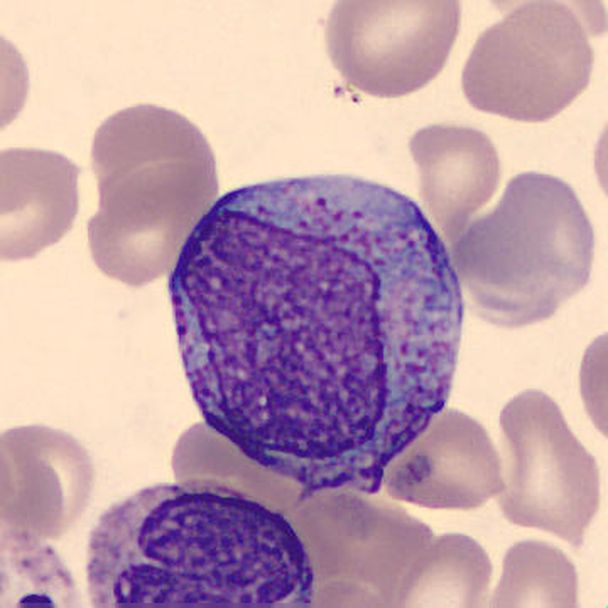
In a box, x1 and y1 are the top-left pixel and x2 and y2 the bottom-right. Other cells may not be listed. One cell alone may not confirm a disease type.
Stained blood film.
x1=168 y1=173 x2=461 y2=492: promyelocyte